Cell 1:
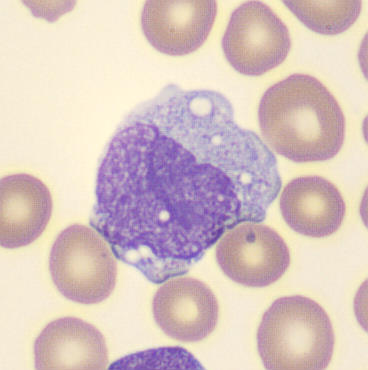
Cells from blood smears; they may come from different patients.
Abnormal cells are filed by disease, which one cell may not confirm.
Monocyte.
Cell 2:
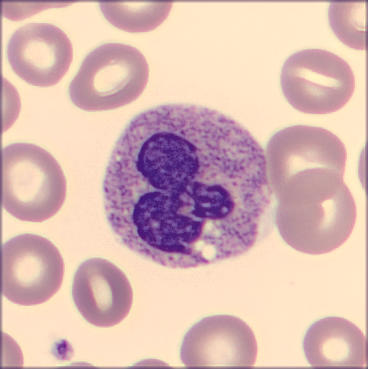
Neutrophil.
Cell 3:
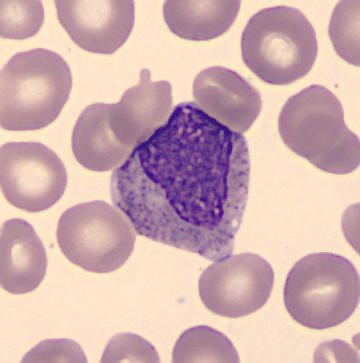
Myelocyte.
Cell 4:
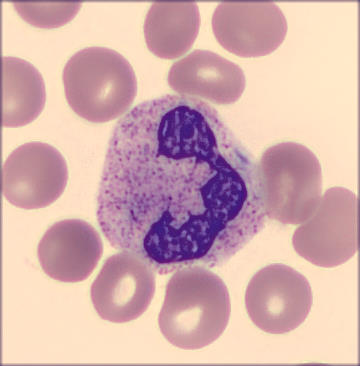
Neutrophil.